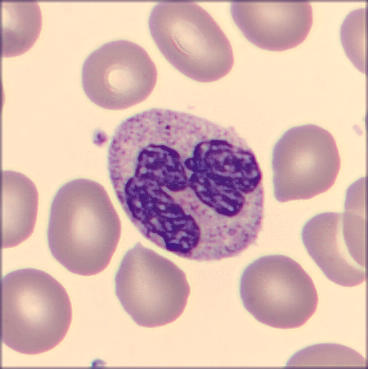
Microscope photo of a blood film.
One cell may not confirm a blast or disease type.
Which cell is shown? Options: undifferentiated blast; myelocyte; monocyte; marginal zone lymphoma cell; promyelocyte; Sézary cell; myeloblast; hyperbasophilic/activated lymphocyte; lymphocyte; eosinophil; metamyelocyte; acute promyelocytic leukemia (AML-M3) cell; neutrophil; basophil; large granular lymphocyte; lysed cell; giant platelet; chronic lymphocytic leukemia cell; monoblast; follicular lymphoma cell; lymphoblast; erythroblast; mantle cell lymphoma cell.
The cell is a neutrophil.